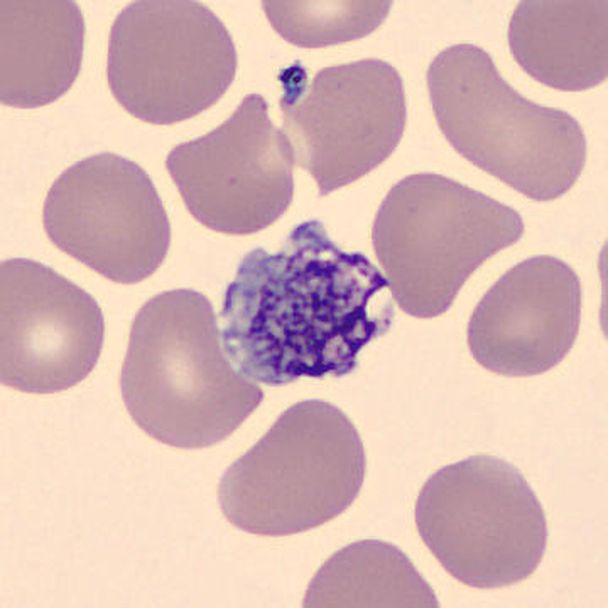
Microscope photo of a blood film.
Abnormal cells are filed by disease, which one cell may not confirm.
Cell type: giant platelet.